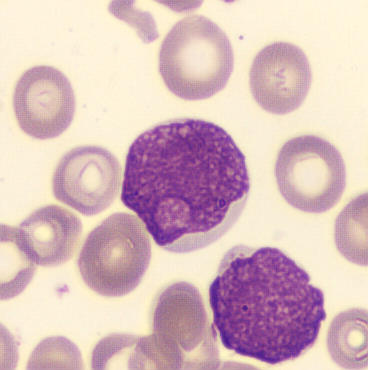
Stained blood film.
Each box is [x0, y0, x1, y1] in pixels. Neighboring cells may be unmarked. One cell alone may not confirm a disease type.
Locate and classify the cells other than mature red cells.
Lymphoblast: [119, 114, 254, 255]
Lymphoblast: [202, 243, 304, 368]